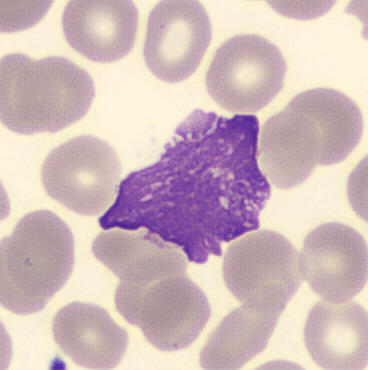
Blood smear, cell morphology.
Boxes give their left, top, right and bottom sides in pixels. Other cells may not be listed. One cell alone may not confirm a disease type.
Lysed cell: left=106, top=108, right=271, bottom=265